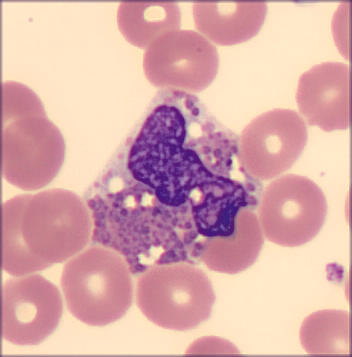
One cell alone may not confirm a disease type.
Blood smear, cell morphology.
Classified as an eosinophil.